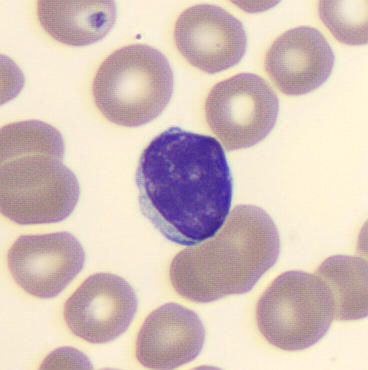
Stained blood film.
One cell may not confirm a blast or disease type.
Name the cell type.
Chronic lymphocytic leukemia cell.